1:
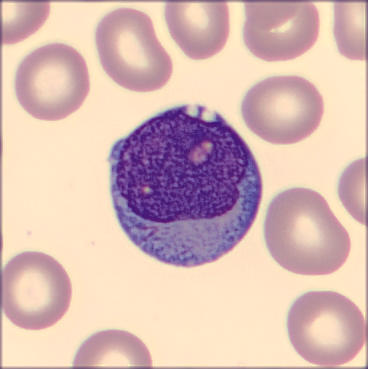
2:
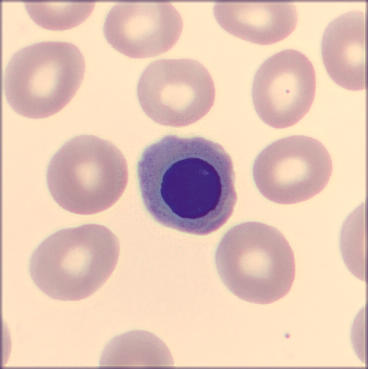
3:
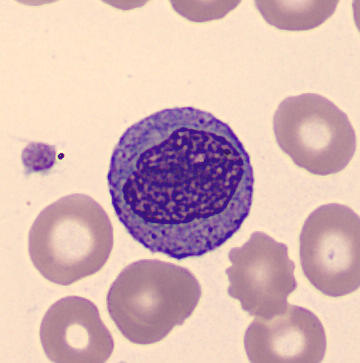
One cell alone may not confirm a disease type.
Stained blood films; one typed cell per picture, not always from one patient.
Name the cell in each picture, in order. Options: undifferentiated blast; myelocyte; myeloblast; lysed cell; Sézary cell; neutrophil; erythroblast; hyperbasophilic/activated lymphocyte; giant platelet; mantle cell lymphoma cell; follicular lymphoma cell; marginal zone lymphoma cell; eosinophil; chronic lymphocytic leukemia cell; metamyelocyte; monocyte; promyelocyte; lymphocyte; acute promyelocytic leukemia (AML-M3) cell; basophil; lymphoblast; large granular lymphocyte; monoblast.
1: myeloblast
2: erythroblast
3: monocyte